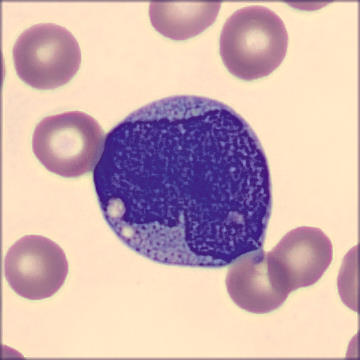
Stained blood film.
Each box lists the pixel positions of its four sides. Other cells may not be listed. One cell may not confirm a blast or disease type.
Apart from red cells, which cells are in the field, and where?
Acute promyelocytic leukemia (AML-M3) cell: left=90, top=92, right=275, bottom=271